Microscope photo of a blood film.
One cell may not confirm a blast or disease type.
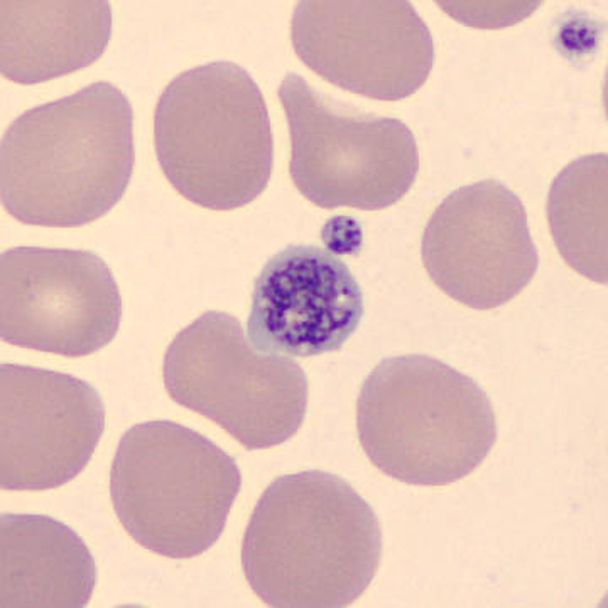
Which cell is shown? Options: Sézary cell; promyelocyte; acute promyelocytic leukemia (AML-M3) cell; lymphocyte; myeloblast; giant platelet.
Giant platelet.